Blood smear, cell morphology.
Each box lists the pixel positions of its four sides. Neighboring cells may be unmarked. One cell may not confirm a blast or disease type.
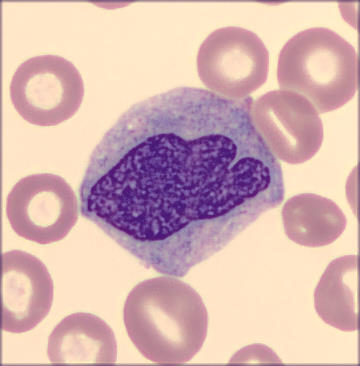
left=78, top=84, right=285, bottom=275: monocyte